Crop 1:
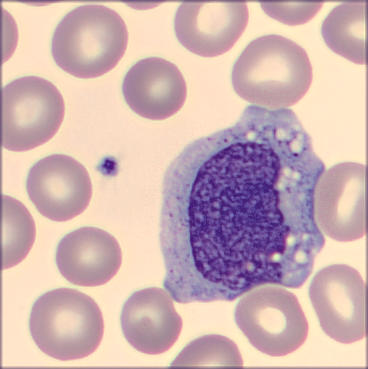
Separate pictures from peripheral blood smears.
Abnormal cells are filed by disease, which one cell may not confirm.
Monocyte.
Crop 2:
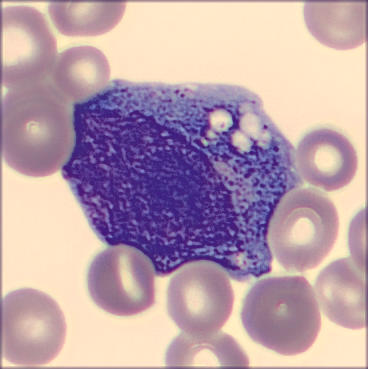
Promyelocyte.
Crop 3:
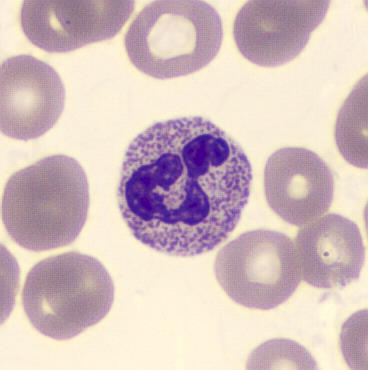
Neutrophil.